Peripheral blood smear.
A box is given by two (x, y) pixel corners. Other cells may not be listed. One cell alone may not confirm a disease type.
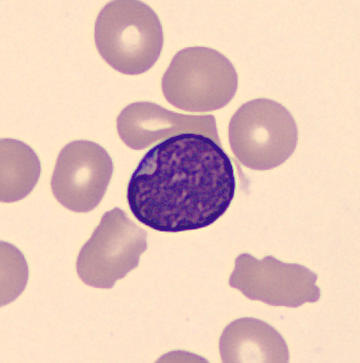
(125, 116)-(236, 234): lymphoblast